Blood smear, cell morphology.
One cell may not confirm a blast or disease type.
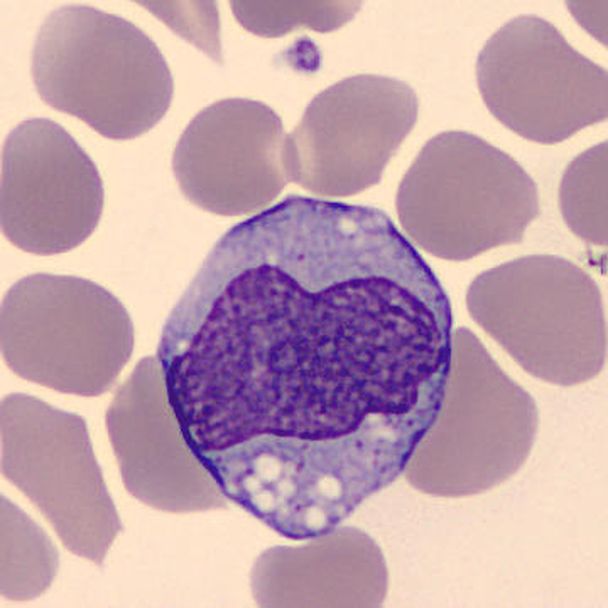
The cell is a monocyte.